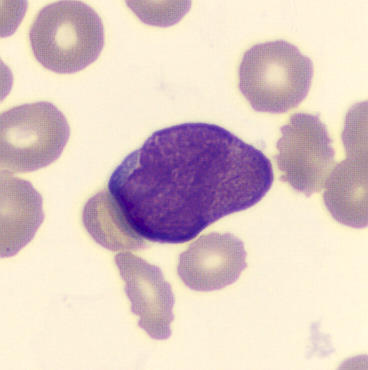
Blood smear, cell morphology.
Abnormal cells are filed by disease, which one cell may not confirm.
The cell is an acute promyelocytic leukemia (AML-M3) cell.